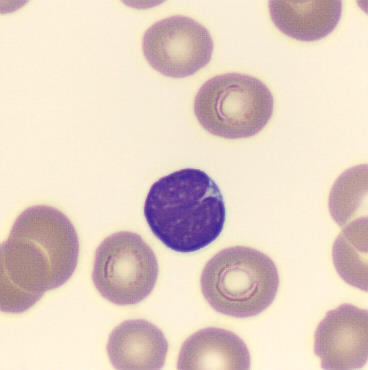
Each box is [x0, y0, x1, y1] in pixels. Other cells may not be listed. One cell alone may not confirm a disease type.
Stained blood film.
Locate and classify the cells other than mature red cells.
Follicular lymphoma cell: [140, 165, 228, 254]